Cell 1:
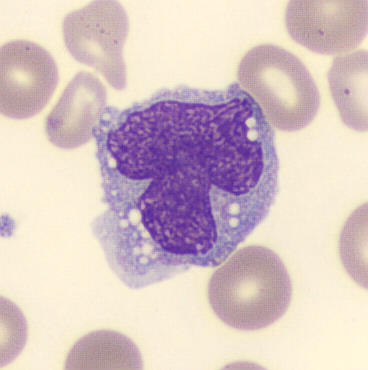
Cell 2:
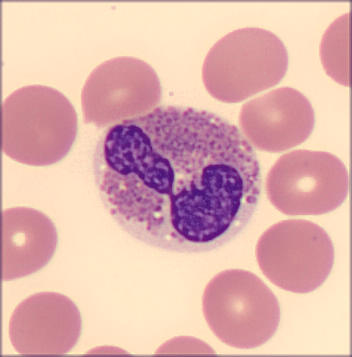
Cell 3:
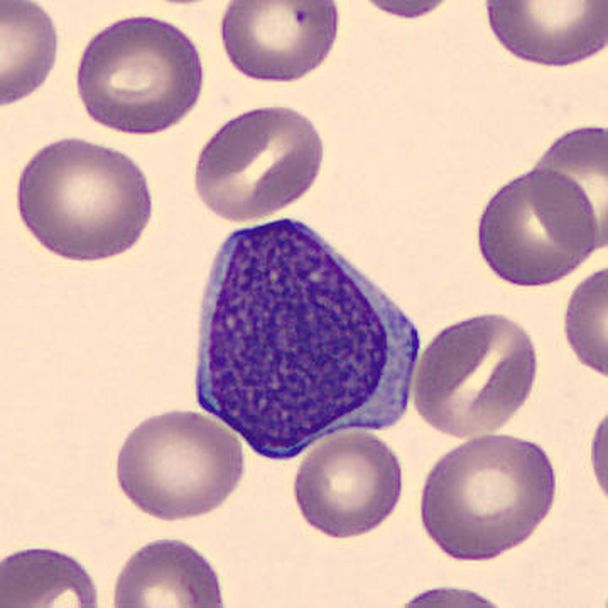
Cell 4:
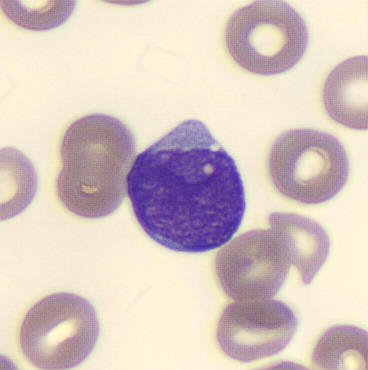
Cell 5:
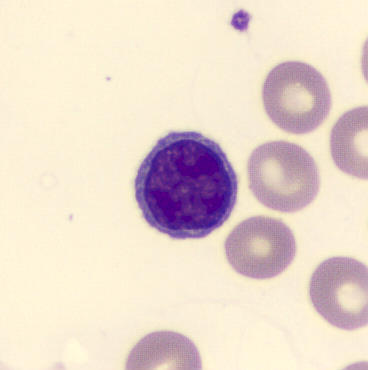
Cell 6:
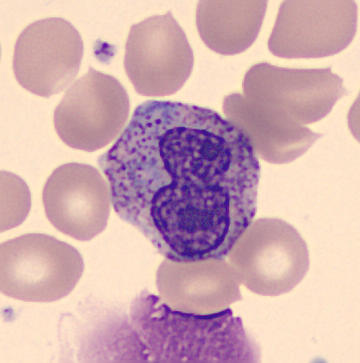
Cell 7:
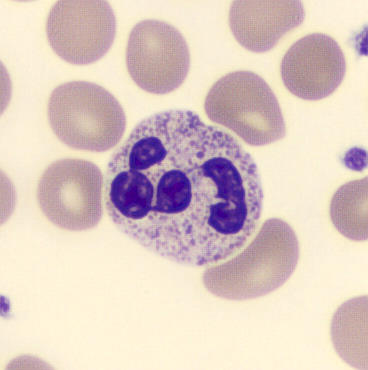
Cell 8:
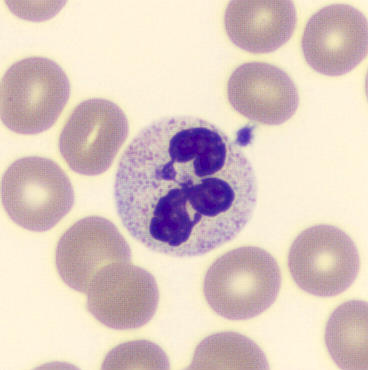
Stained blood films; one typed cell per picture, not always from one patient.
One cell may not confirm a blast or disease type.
Cell 1: monocyte
Cell 2: eosinophil
Cell 3: undifferentiated blast
Cell 4: myeloblast
Cell 5: lymphocyte
Cell 6: metamyelocyte
Cell 7: neutrophil
Cell 8: neutrophil